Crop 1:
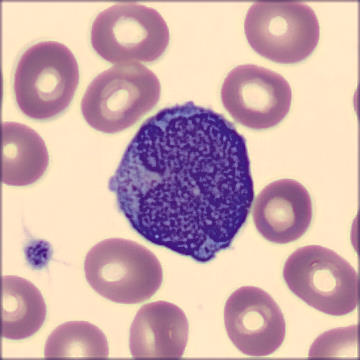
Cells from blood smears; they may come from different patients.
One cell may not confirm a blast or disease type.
Acute promyelocytic leukemia (AML-M3) cell.
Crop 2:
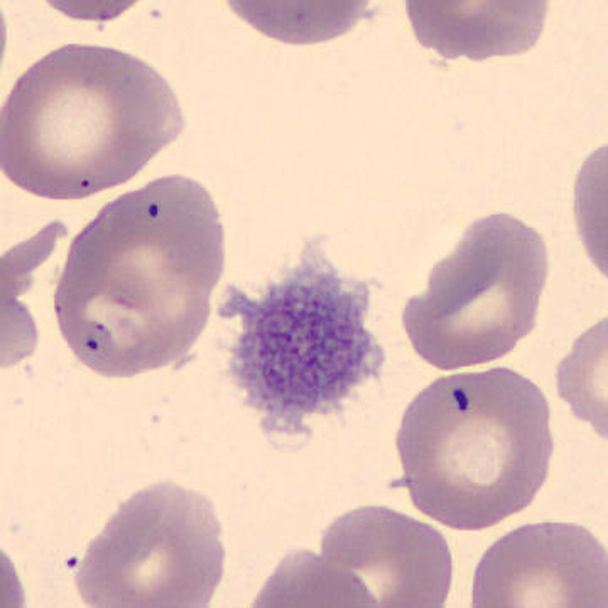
Giant platelet.
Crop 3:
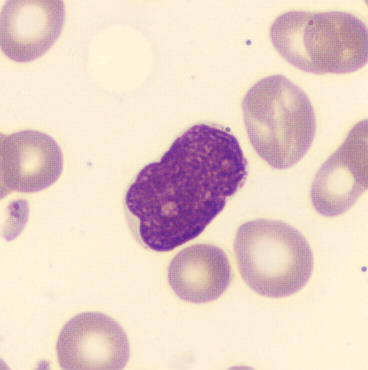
Lymphoblast.
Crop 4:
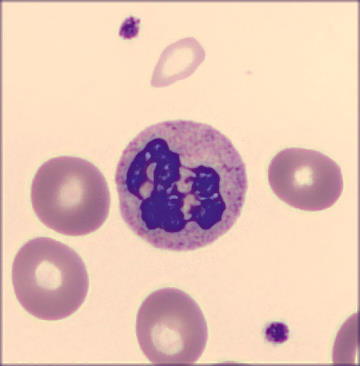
Neutrophil.